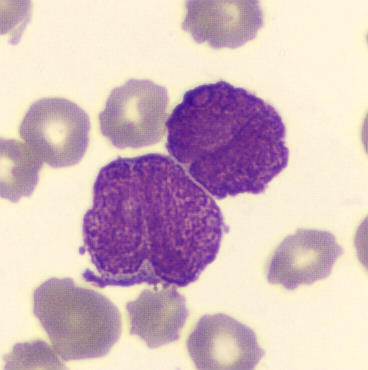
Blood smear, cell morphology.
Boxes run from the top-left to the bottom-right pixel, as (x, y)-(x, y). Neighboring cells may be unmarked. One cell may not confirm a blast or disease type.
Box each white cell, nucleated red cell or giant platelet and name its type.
Acute promyelocytic leukemia (AML-M3) cell: (78, 152)-(227, 291)
Acute promyelocytic leukemia (AML-M3) cell: (164, 78)-(289, 201)